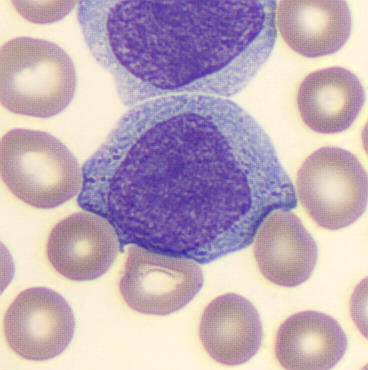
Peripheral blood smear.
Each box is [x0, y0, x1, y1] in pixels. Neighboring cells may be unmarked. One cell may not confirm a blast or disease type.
Monoblast: [74, 0, 283, 115]
Monoblast: [74, 87, 299, 268]